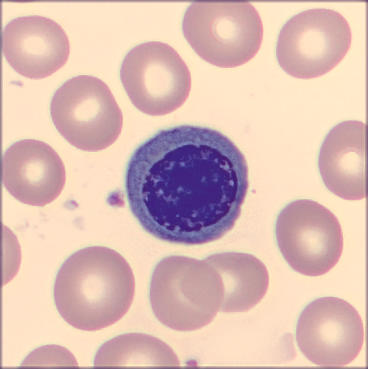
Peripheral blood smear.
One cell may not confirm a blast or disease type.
Erythroblast.